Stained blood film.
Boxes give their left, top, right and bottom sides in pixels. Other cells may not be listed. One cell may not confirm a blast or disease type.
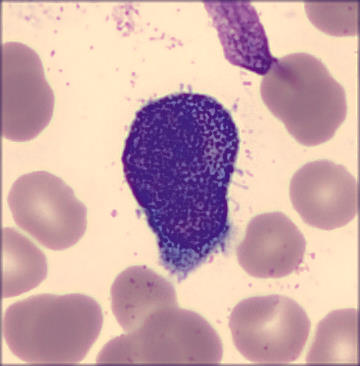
Acute promyelocytic leukemia (AML-M3) cell: left=120, top=91, right=242, bottom=279